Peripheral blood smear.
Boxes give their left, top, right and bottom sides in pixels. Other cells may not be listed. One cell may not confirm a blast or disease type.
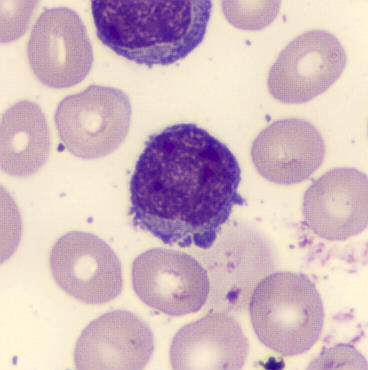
Lymphoblast: left=126, top=119, right=244, bottom=248